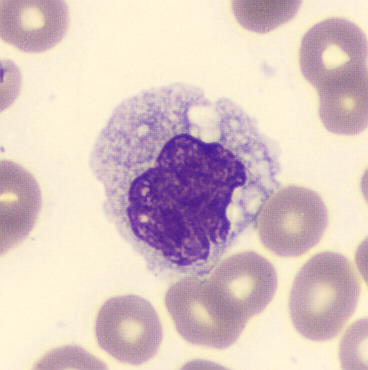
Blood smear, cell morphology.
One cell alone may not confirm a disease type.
Cell type: monocyte.